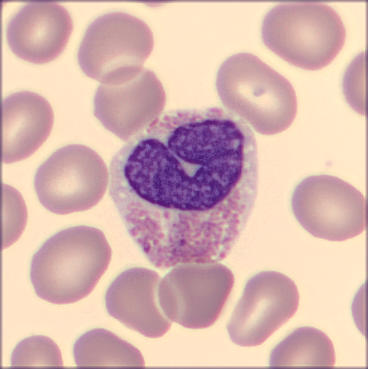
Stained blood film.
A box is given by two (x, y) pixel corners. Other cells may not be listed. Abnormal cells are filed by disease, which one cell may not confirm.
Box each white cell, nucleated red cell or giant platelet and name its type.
Eosinophil: (106, 107)-(260, 269)